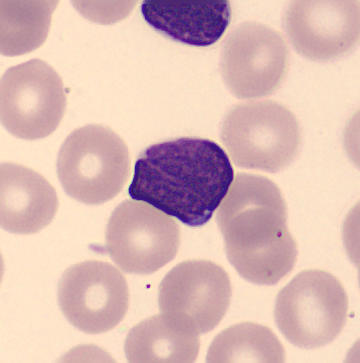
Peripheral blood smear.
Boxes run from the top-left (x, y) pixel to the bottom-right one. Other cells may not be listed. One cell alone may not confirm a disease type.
Follicular lymphoma cell: (127, 134) to (233, 226)